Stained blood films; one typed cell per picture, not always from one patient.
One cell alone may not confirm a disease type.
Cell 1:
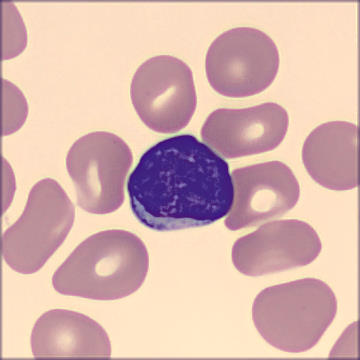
Chronic lymphocytic leukemia cell.
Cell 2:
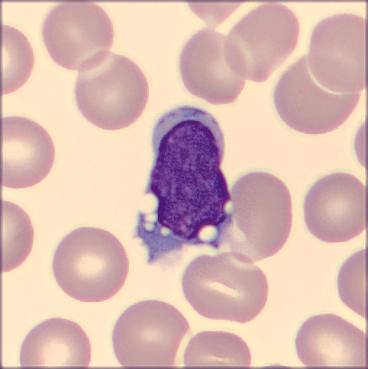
Chronic lymphocytic leukemia cell.
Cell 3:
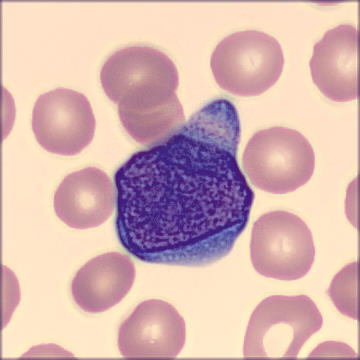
Lymphoblast.